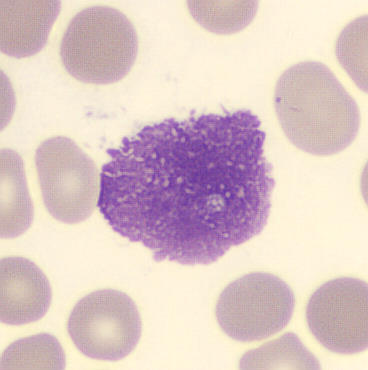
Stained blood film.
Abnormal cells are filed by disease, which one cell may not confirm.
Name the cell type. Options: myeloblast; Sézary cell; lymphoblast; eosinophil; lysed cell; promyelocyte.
The cell is a lysed cell.